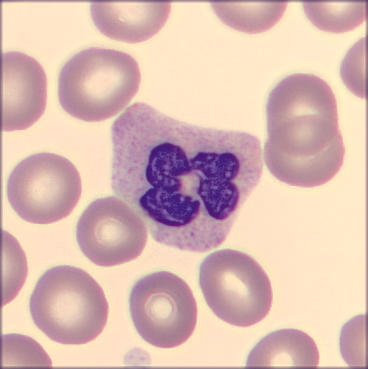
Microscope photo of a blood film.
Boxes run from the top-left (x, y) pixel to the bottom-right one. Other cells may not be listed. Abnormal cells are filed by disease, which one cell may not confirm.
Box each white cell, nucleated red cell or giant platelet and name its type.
Neutrophil: (108, 102) to (262, 254)